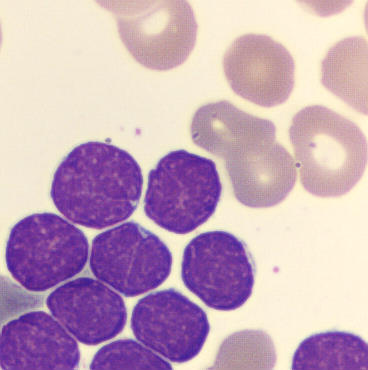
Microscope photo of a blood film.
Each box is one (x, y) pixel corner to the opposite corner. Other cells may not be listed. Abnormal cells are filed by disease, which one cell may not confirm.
8 cells are marked: follicular lymphoma cell (8).
Follicular lymphoma cell: (2, 211) to (87, 290)
Follicular lymphoma cell: (3, 304) to (71, 370)
Follicular lymphoma cell: (49, 138) to (144, 230)
Follicular lymphoma cell: (52, 279) to (125, 337)
Follicular lymphoma cell: (110, 219) to (166, 291)
Follicular lymphoma cell: (136, 294) to (199, 357)
Follicular lymphoma cell: (142, 147) to (222, 233)
Follicular lymphoma cell: (179, 229) to (259, 311)